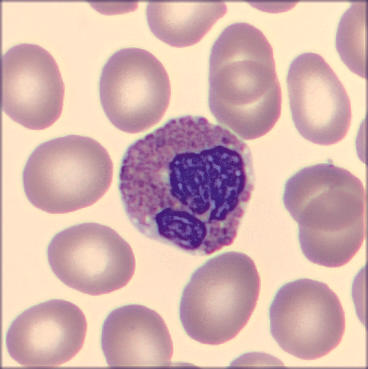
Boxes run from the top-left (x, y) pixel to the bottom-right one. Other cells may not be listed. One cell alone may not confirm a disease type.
Microscope photo of a blood film.
Eosinophil: (116, 114) to (255, 258)